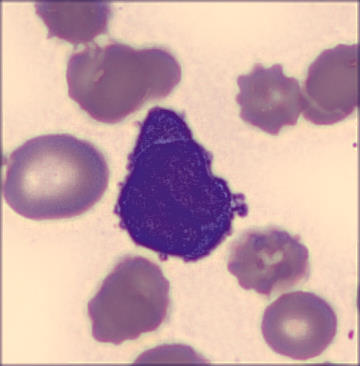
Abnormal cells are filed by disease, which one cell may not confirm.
Stained blood film.
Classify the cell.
Acute promyelocytic leukemia (AML-M3) cell.